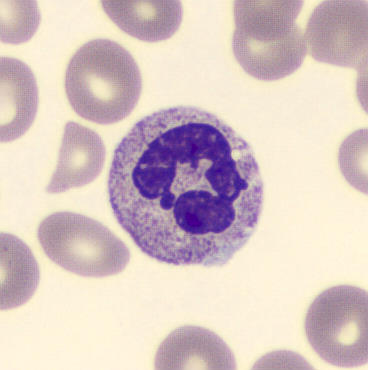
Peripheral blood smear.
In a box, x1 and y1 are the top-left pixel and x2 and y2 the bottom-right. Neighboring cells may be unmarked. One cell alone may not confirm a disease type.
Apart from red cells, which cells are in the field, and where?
Neutrophil: x1=106 y1=104 x2=266 y2=270